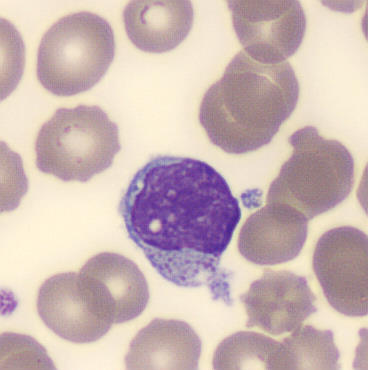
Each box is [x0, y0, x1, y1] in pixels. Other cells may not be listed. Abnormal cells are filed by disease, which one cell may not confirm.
Peripheral blood smear.
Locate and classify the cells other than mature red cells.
Large granular lymphocyte: [118, 152, 241, 288]